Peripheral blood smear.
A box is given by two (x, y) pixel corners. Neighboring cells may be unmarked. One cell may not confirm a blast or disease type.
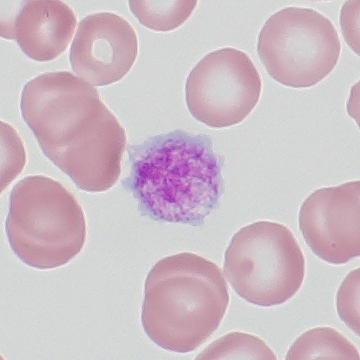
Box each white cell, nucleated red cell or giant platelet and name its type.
Giant platelet: (124, 125)-(228, 232)